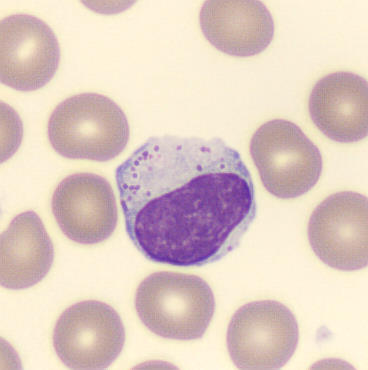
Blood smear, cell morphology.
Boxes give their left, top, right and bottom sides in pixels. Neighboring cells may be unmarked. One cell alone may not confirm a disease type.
Large granular lymphocyte: left=114, top=130, right=258, bottom=270